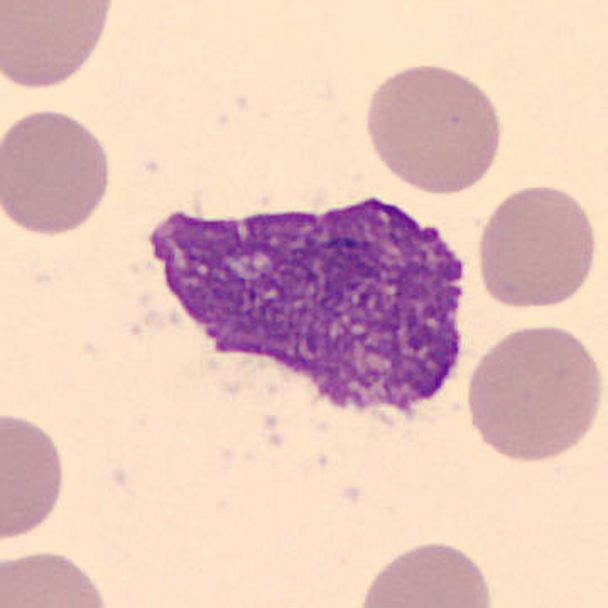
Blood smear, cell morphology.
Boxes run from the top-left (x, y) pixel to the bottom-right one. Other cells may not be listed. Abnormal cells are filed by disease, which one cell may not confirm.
(151, 194) to (468, 420): lysed cell